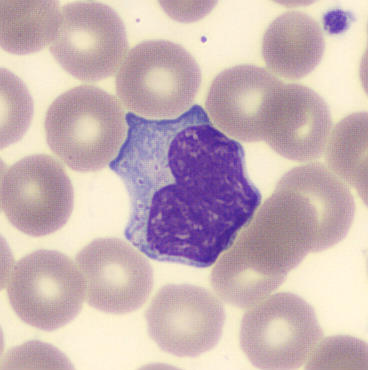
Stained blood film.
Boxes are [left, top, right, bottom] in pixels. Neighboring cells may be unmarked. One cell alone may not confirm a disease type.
[106, 104, 259, 268]: hyperbasophilic/activated lymphocyte